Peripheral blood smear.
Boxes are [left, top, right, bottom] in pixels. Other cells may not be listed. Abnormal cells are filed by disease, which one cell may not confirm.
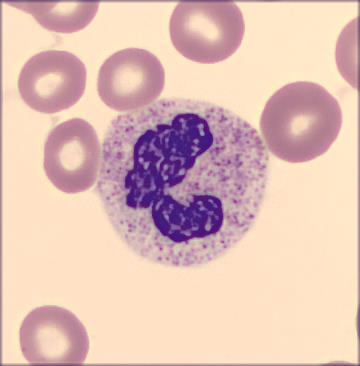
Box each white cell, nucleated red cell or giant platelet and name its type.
Neutrophil: [94, 95, 270, 270]